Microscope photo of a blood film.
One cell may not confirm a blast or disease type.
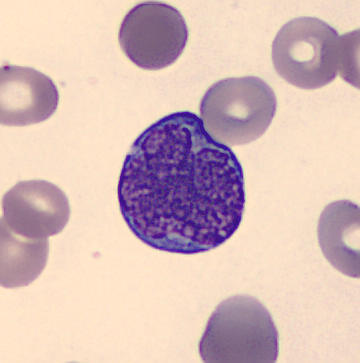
Lymphoblast.